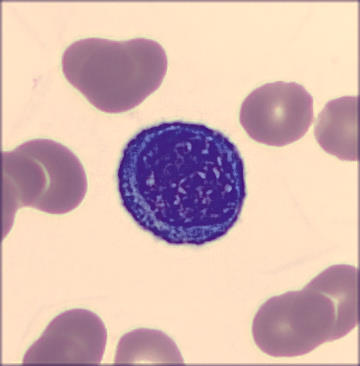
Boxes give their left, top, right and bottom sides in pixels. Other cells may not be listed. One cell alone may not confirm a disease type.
Peripheral blood smear.
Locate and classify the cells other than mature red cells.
Hyperbasophilic/activated lymphocyte: left=115, top=117, right=249, bottom=248